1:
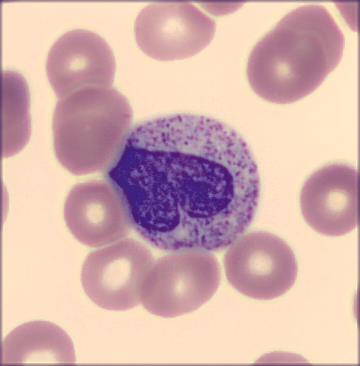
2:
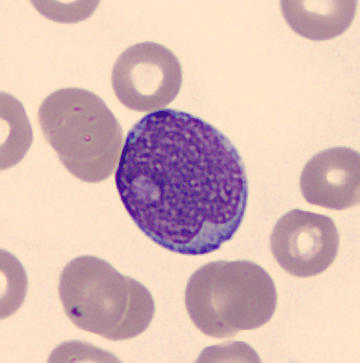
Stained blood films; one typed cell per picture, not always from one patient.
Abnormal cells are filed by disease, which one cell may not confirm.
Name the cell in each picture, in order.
1: neutrophil
2: myeloblast